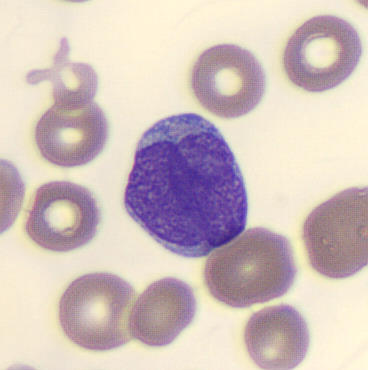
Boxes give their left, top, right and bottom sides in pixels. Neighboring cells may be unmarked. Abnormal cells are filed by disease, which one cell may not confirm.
Peripheral blood smear.
Myeloblast: left=121, top=109, right=253, bottom=261